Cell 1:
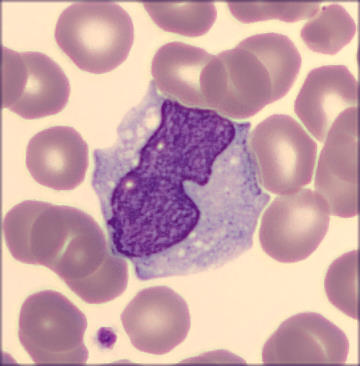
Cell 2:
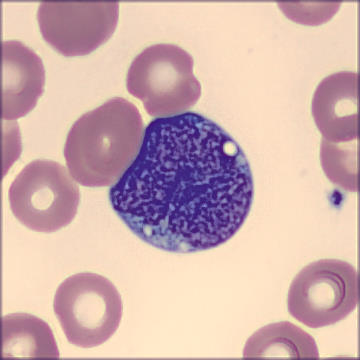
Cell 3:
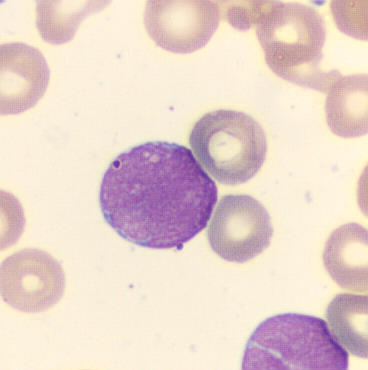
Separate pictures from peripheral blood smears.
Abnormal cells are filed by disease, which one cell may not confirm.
Cell 1: monocyte
Cell 2: undifferentiated blast
Cell 3: lymphoblast